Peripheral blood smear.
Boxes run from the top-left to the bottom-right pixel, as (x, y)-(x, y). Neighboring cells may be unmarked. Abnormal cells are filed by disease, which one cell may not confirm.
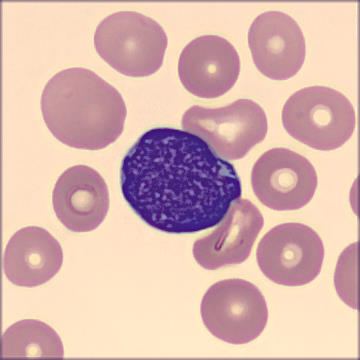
Lymphoblast: (118, 125)-(242, 235)